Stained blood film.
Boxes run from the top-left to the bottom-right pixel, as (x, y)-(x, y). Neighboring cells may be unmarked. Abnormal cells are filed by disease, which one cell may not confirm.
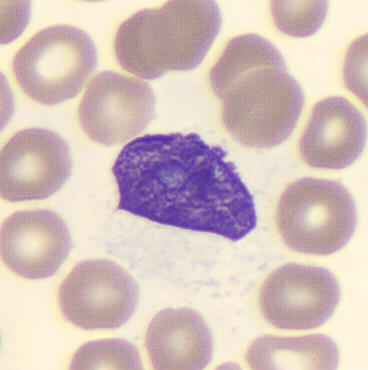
(110, 127)-(257, 240): lysed cell